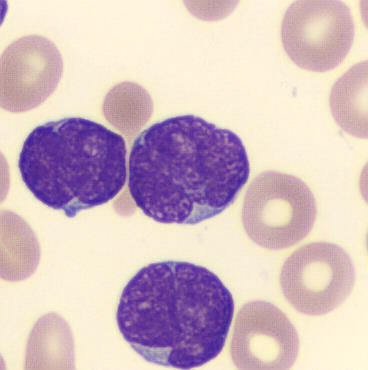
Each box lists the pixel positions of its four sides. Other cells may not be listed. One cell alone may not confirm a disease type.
Blood smear, cell morphology.
3 cells are marked: mantle cell lymphoma cell (3).
Mantle cell lymphoma cell: left=16, top=115, right=131, bottom=217
Mantle cell lymphoma cell: left=114, top=254, right=235, bottom=368
Mantle cell lymphoma cell: left=126, top=111, right=251, bottom=228